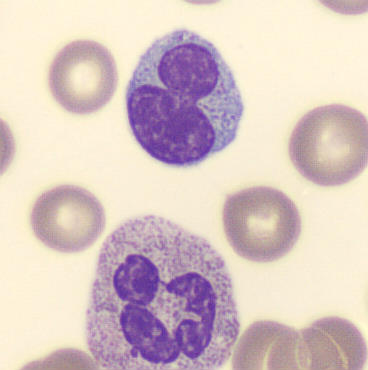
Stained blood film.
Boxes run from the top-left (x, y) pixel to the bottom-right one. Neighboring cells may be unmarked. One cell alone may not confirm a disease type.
Large granular lymphocyte: (123, 26) to (246, 168)